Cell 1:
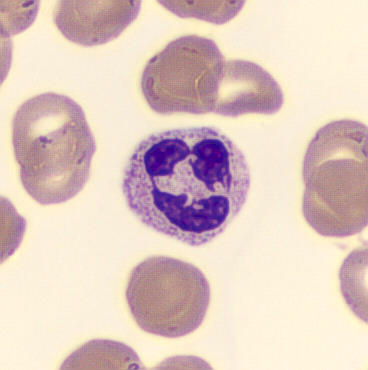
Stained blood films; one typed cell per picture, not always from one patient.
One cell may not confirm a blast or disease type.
Neutrophil.
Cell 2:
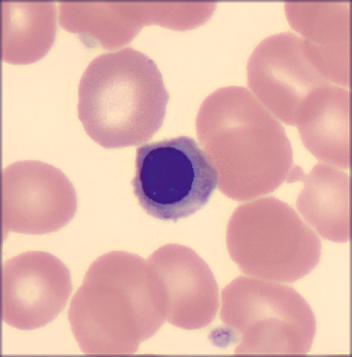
Erythroblast.
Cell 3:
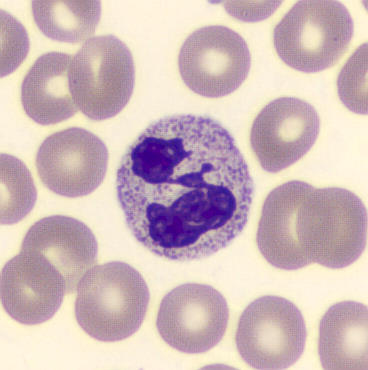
Neutrophil.
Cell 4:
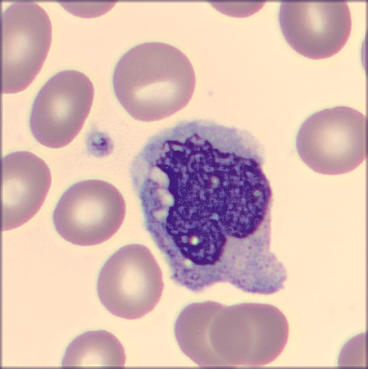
Monocyte.
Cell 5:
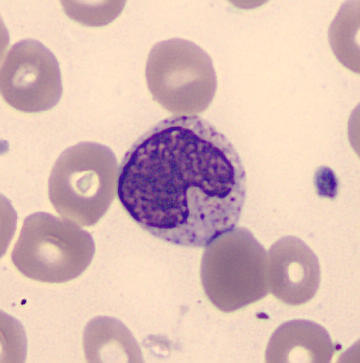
Metamyelocyte.
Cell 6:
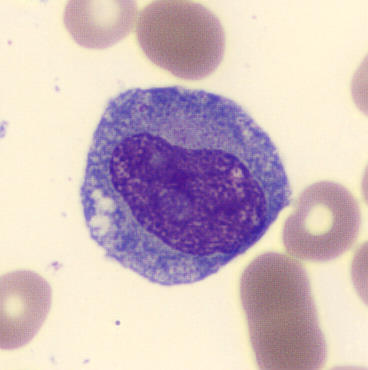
Monoblast.